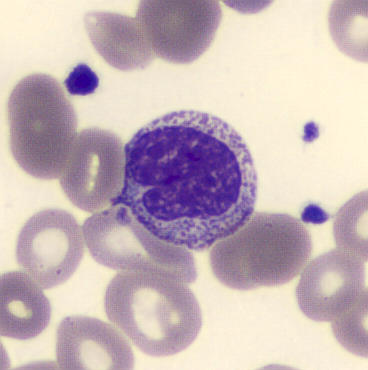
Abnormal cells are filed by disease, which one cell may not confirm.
Stained blood film.
The cell is a metamyelocyte.